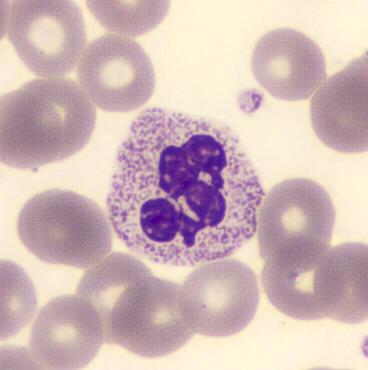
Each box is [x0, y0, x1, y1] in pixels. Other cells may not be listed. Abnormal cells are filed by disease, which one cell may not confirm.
Peripheral blood smear.
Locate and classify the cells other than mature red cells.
Neutrophil: [103, 106, 263, 268]